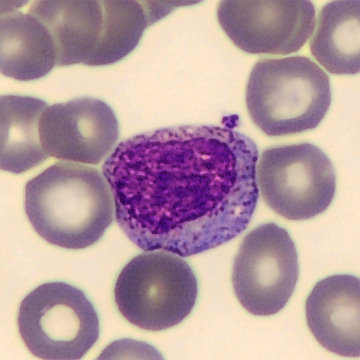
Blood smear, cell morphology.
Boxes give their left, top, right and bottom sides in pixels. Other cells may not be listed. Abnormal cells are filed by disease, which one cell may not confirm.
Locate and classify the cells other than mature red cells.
Myelocyte: left=101, top=116, right=262, bottom=259